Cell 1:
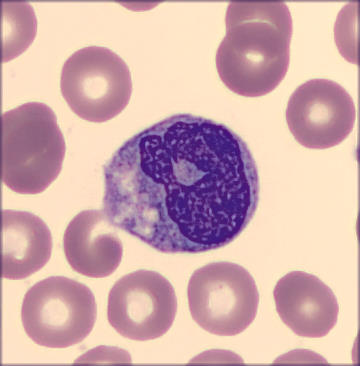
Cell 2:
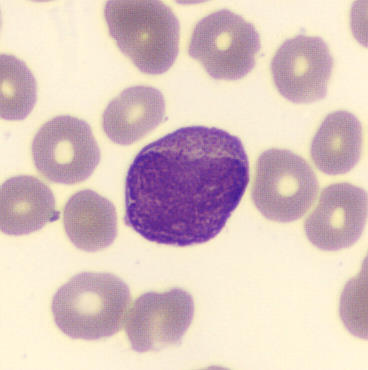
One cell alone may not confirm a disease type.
Cells from blood smears; they may come from different patients.
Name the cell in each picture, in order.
Cell 1: monocyte
Cell 2: acute promyelocytic leukemia (AML-M3) cell